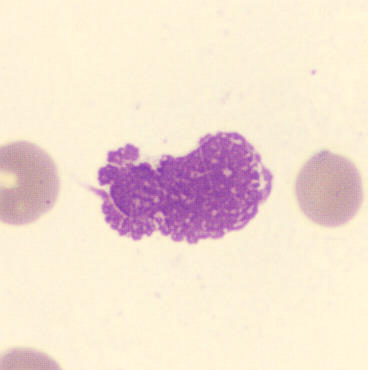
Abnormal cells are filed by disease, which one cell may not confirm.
Stained blood film.
Lysed cell.